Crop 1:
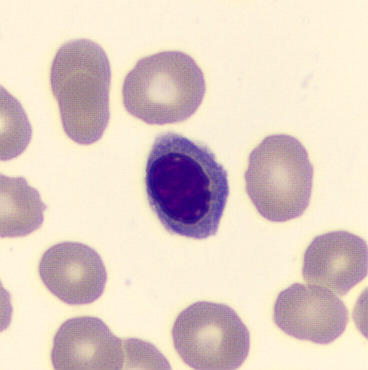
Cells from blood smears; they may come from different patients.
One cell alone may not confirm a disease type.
Erythroblast.
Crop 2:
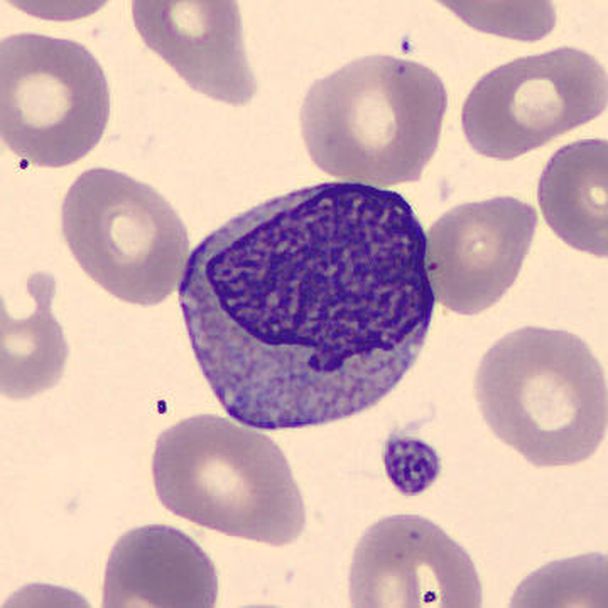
Myelocyte.
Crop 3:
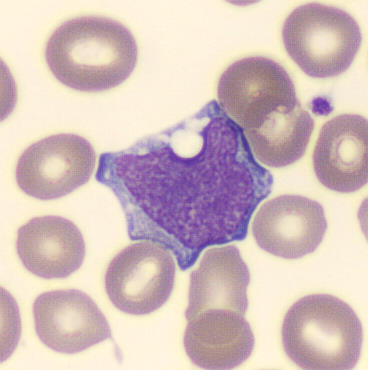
Undifferentiated blast.
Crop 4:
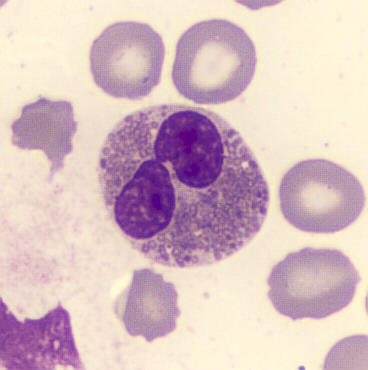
Eosinophil.
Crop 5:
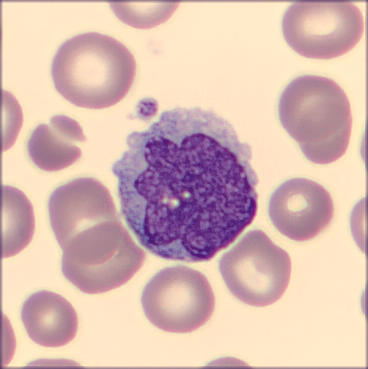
Monocyte.
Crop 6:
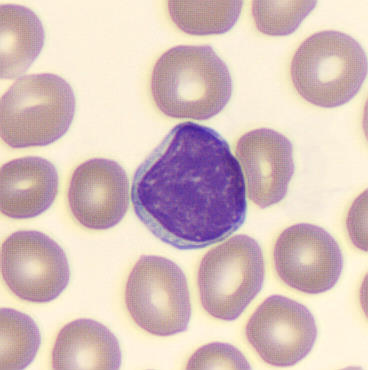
Chronic lymphocytic leukemia cell.